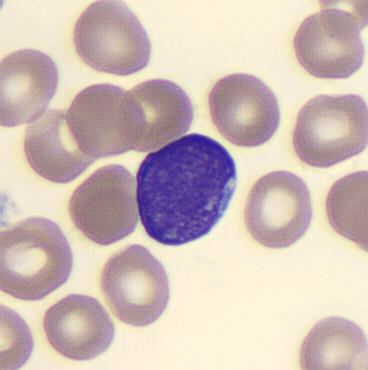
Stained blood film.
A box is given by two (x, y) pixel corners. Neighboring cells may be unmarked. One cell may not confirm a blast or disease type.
(134, 131)-(240, 248): undifferentiated blast